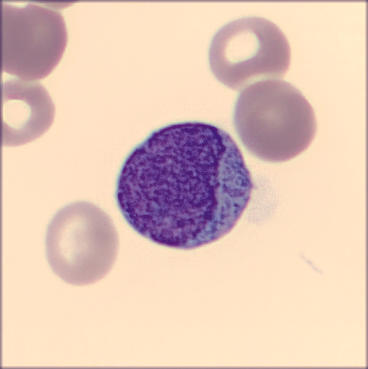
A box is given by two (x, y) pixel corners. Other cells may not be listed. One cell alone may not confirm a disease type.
Stained blood film.
Myeloblast: (113, 119)-(255, 251)